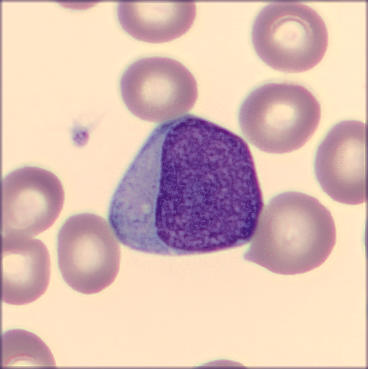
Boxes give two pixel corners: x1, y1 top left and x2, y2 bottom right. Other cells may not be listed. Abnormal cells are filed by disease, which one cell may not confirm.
Stained blood film.
x1=106 y1=113 x2=264 y2=259: myeloblast